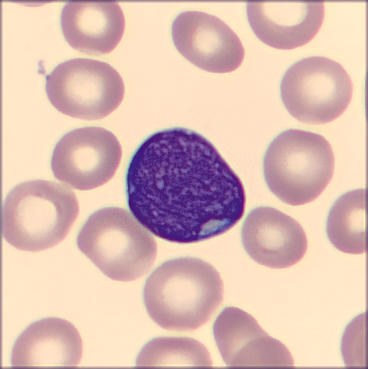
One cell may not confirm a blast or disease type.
Stained blood film.
Classified as a lymphoblast.